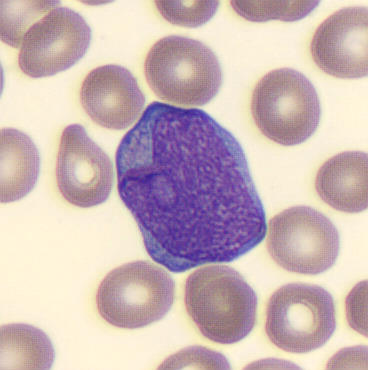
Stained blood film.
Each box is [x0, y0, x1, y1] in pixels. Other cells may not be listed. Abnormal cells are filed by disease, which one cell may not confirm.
Myeloblast: [110, 98, 272, 277]